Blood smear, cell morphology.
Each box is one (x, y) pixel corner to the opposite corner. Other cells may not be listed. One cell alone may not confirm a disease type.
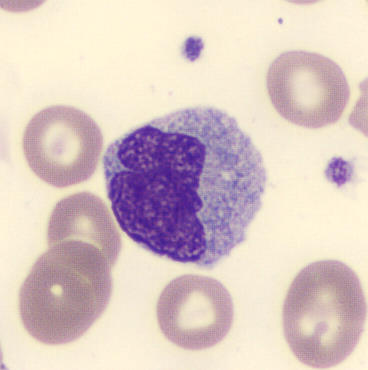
Monocyte: (102, 105) to (268, 270)